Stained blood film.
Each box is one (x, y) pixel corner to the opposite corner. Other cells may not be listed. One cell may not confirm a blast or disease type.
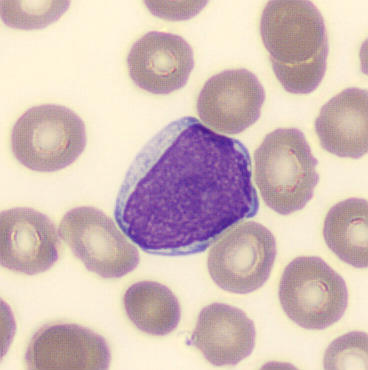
(111, 113) to (261, 259): myeloblast